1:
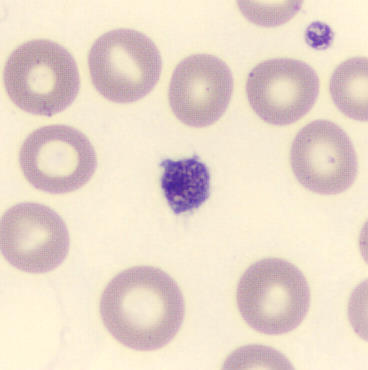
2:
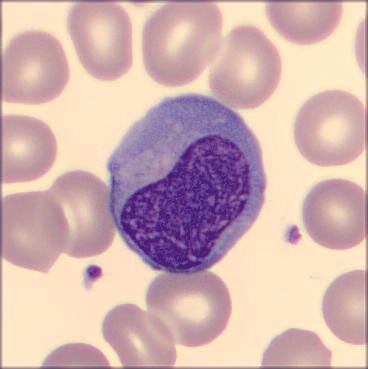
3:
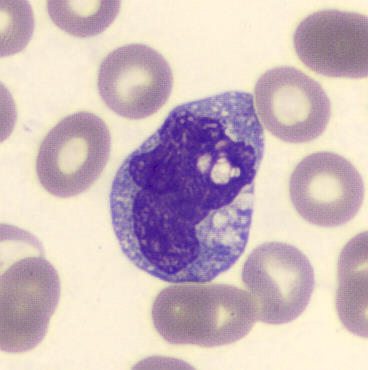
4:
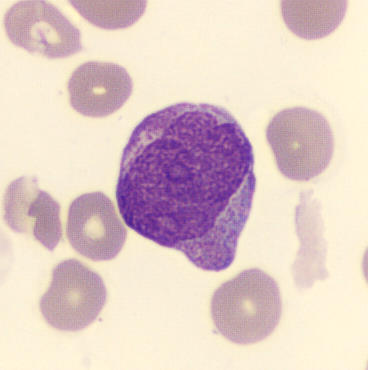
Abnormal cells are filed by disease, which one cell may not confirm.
Separate pictures from peripheral blood smears.
1: giant platelet
2: hyperbasophilic/activated lymphocyte
3: monocyte
4: acute promyelocytic leukemia (AML-M3) cell